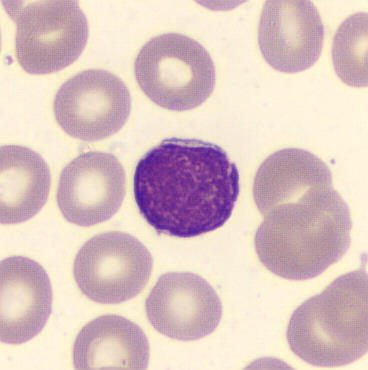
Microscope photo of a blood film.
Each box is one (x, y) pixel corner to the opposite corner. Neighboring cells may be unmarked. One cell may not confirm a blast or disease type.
Lymphocyte: (124, 134) to (235, 241)